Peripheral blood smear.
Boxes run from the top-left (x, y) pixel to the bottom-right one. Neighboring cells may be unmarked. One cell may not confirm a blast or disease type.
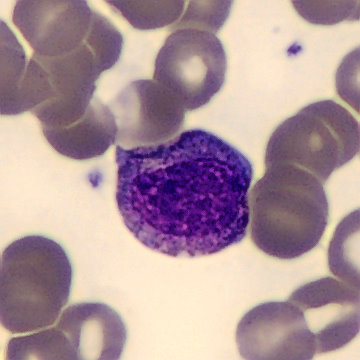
(113, 125) to (255, 260): myelocyte